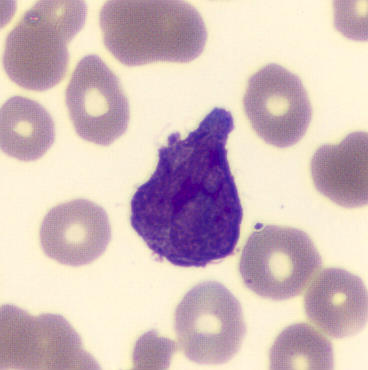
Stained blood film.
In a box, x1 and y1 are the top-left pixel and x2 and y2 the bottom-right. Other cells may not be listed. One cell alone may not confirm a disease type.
Acute promyelocytic leukemia (AML-M3) cell: x1=128 y1=107 x2=246 y2=271